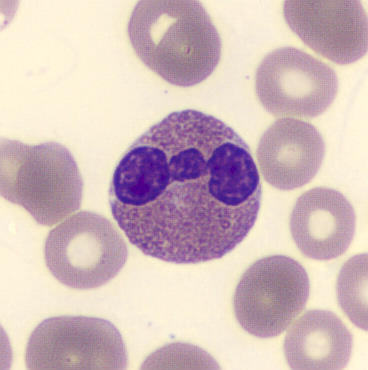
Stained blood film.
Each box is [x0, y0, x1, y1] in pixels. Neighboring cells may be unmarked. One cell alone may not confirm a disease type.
Eosinophil: [107, 108, 265, 267]